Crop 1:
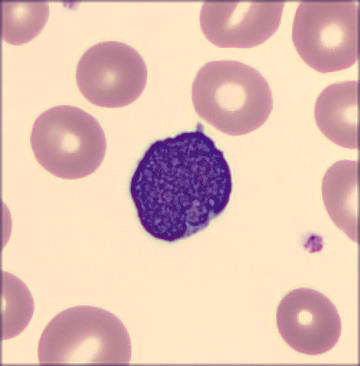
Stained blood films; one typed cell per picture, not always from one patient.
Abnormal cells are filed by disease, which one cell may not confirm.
Lymphoblast.
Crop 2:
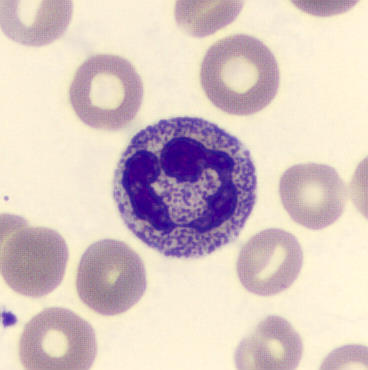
Neutrophil.